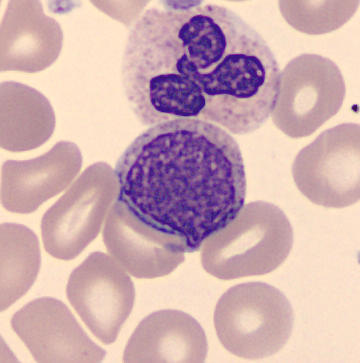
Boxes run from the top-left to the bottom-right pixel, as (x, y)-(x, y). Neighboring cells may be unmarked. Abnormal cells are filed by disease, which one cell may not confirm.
Blood smear, cell morphology.
Myelocyte: (112, 115)-(248, 254)